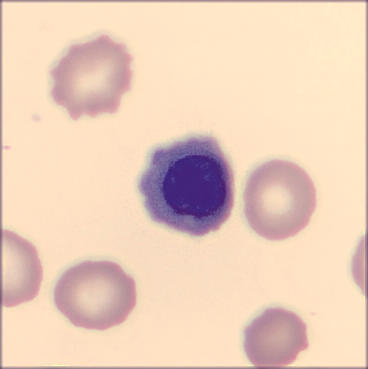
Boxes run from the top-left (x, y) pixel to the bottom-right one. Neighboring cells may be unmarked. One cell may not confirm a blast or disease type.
Microscope photo of a blood film.
Erythroblast: (137, 133) to (233, 238)